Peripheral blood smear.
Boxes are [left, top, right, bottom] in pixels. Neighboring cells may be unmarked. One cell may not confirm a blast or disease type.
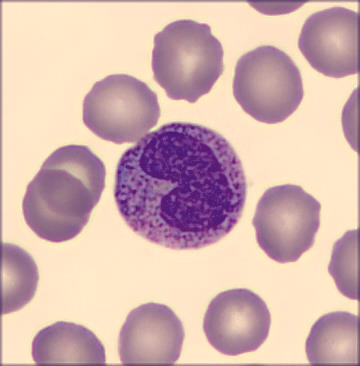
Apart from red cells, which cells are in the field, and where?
Metamyelocyte: [111, 120, 249, 253]